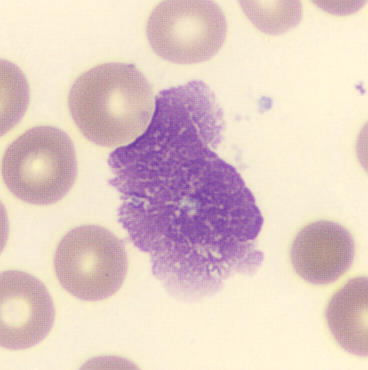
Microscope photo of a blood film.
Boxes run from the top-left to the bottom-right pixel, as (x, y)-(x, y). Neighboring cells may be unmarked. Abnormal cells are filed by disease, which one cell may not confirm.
(104, 79)-(265, 304): lysed cell